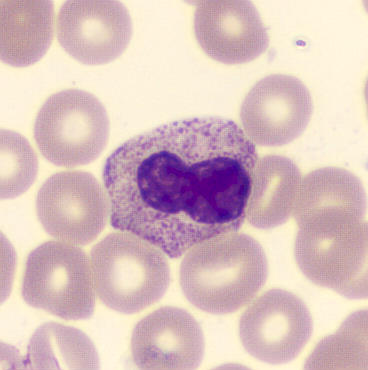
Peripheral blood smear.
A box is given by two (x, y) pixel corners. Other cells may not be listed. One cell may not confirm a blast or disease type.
(100, 113)-(258, 261): metamyelocyte